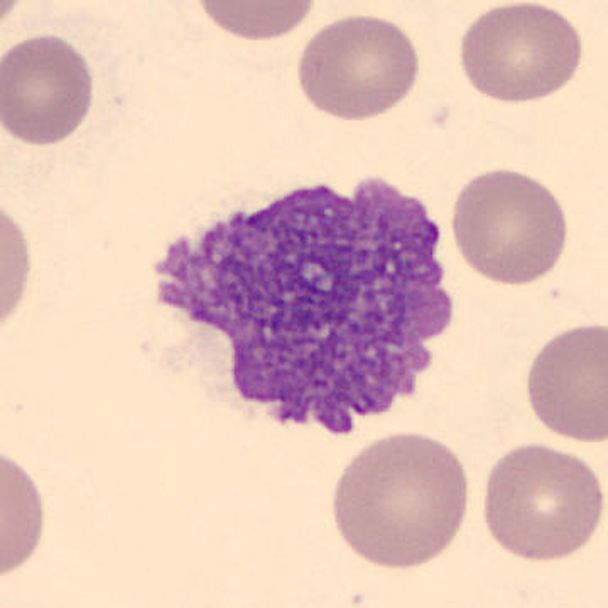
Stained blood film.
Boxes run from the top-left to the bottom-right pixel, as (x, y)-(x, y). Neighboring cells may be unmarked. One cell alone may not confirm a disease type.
Lysed cell: (153, 179)-(449, 435)